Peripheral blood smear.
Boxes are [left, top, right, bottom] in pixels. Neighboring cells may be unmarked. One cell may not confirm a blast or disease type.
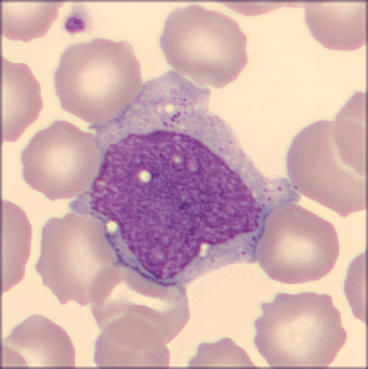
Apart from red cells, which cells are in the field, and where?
Monocyte: [78, 71, 269, 290]